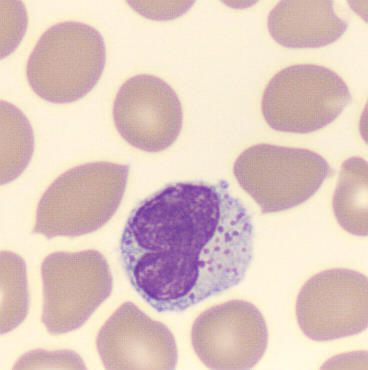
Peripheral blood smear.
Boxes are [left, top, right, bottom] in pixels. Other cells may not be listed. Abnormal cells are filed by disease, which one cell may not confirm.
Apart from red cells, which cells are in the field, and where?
Large granular lymphocyte: [116, 176, 256, 316]